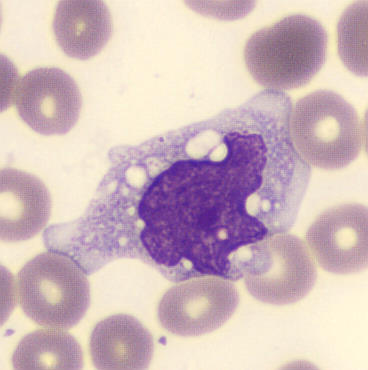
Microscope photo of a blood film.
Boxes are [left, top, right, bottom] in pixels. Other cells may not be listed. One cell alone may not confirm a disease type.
Monocyte: [48, 103, 319, 286]